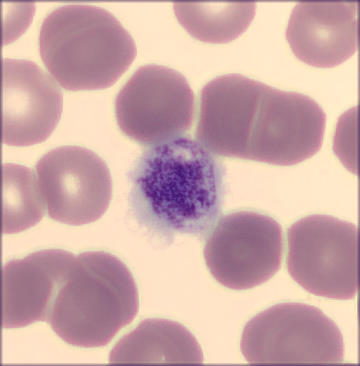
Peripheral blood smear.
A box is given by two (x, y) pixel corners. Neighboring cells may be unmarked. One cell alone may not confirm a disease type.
Giant platelet: (126, 135)-(224, 238)